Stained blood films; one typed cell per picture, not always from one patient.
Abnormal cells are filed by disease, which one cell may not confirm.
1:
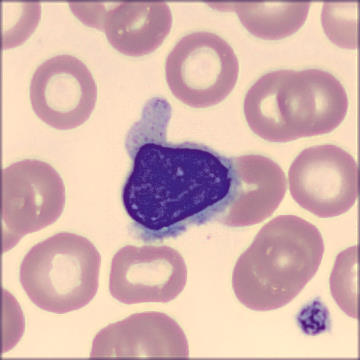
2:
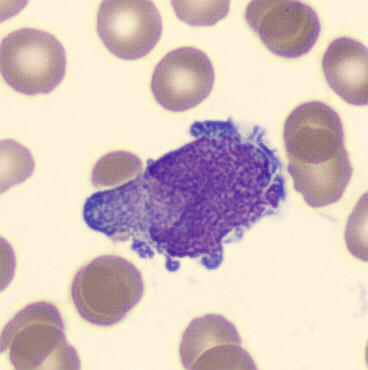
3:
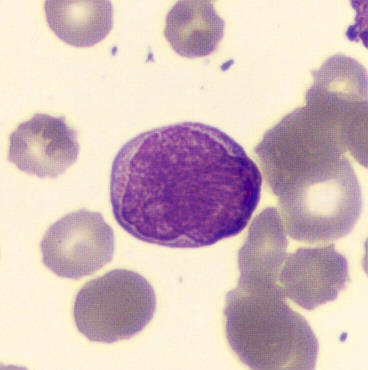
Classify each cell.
1: large granular lymphocyte
2: acute promyelocytic leukemia (AML-M3) cell
3: acute promyelocytic leukemia (AML-M3) cell